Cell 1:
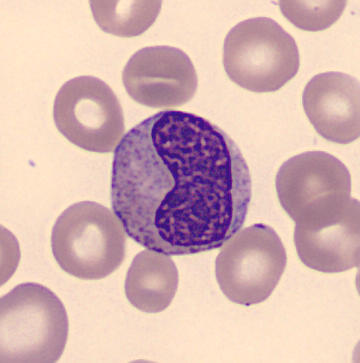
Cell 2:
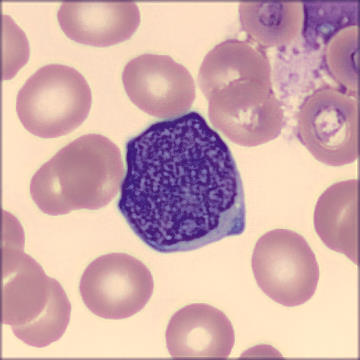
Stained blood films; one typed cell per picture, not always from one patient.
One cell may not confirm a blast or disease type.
Cell 1: metamyelocyte
Cell 2: undifferentiated blast